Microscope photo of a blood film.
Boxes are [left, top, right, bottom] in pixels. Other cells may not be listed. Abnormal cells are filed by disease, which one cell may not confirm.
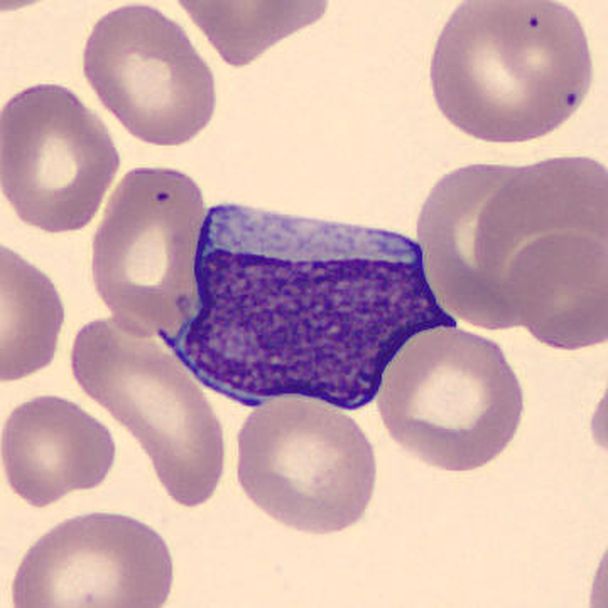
[166, 199, 452, 413]: myeloblast